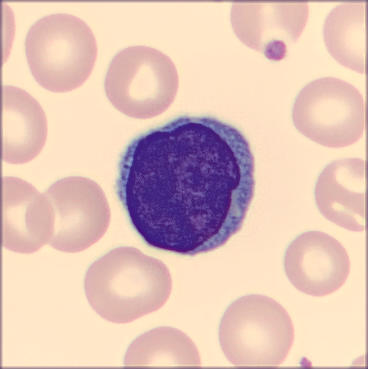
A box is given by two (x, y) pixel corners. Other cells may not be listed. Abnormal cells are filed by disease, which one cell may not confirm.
Microscope photo of a blood film.
(115, 112)-(257, 258): Sézary cell